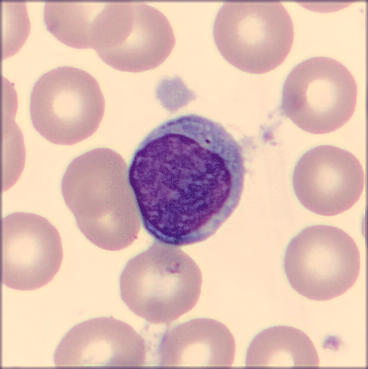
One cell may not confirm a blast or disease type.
Peripheral blood smear.
Cell type: lymphocyte.